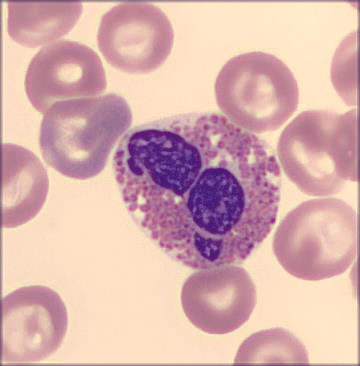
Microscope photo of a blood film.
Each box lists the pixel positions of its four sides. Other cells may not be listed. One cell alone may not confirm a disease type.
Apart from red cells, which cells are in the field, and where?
Eosinophil: left=111, top=108, right=280, bottom=271